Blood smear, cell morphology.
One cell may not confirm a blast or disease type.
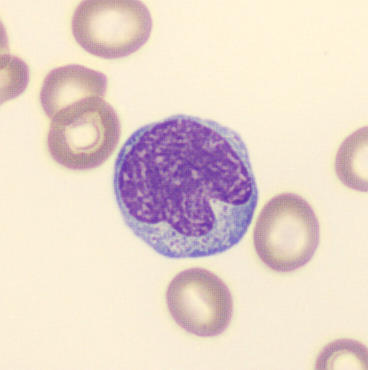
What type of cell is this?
Hyperbasophilic/activated lymphocyte.